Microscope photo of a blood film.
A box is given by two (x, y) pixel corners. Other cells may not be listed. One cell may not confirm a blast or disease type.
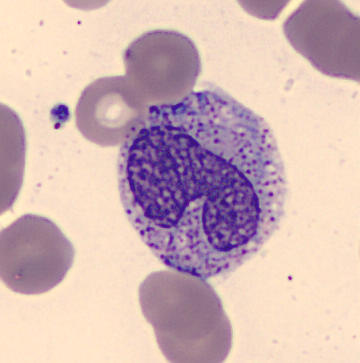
Metamyelocyte: (116, 83)-(288, 281)